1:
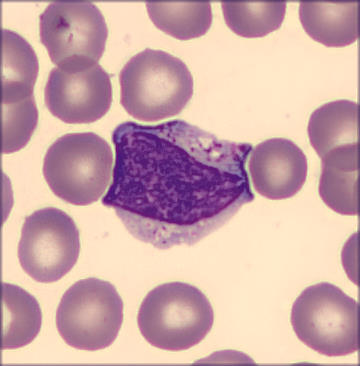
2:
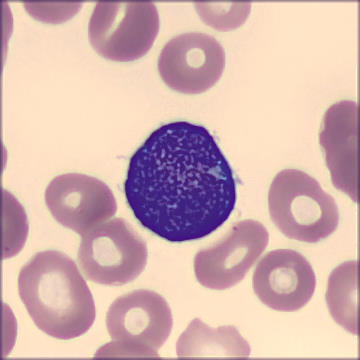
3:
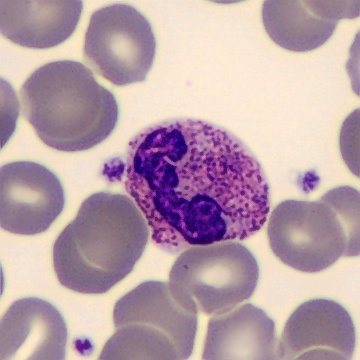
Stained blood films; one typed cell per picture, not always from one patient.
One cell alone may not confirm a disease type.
1: hyperbasophilic/activated lymphocyte
2: undifferentiated blast
3: neutrophil